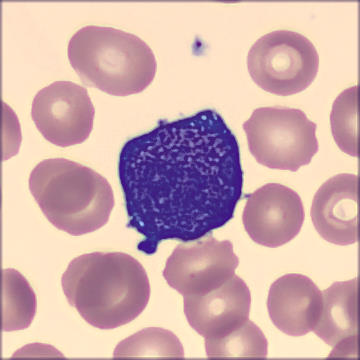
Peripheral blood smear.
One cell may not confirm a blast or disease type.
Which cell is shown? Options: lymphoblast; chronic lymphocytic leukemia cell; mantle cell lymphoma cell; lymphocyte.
The cell is a lymphoblast.